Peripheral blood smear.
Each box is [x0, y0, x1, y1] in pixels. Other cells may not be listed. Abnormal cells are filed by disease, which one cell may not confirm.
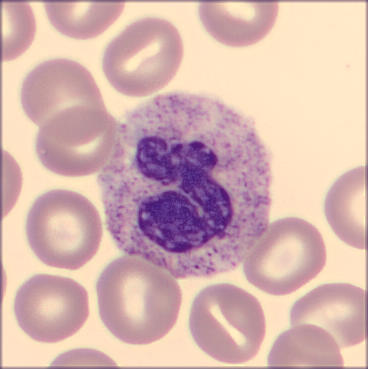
[95, 89, 274, 282]: neutrophil